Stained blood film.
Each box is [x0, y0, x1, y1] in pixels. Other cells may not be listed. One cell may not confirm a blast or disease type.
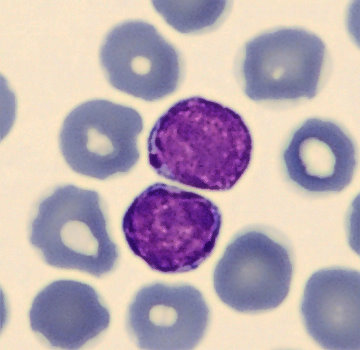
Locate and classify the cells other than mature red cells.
Chronic lymphocytic leukemia cell: [121, 179, 223, 274]
Chronic lymphocytic leukemia cell: [145, 92, 255, 194]